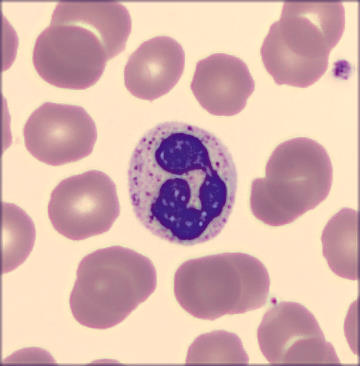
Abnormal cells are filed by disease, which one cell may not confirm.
Stained blood film.
Classified as a neutrophil.